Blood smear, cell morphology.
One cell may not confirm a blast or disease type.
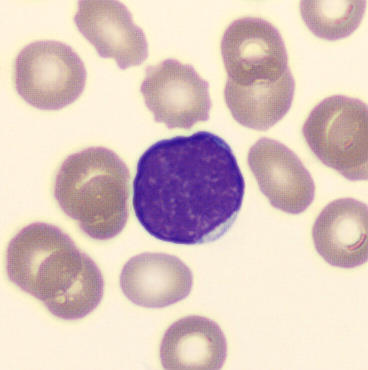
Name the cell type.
Lymphocyte.